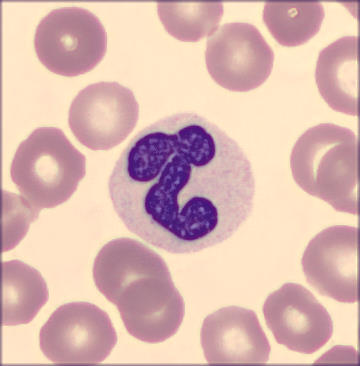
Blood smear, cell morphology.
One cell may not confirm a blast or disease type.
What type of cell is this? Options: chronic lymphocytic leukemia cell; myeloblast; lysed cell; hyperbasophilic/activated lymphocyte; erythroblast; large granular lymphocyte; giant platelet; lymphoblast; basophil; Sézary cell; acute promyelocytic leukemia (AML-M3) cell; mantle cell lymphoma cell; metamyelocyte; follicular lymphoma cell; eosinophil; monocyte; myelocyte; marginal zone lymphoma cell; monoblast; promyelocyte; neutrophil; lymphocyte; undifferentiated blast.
Neutrophil.